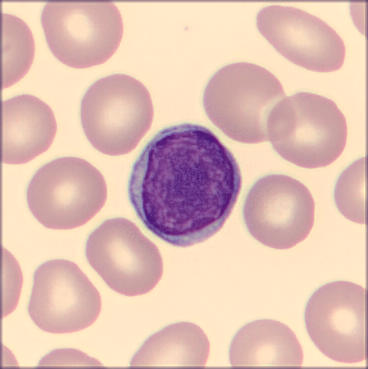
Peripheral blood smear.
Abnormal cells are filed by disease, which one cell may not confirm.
Cell type: lymphocyte.